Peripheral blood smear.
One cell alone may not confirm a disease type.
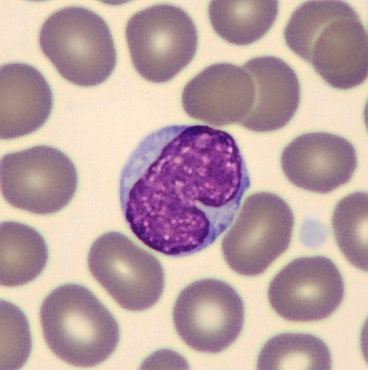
This is a follicular lymphoma cell.